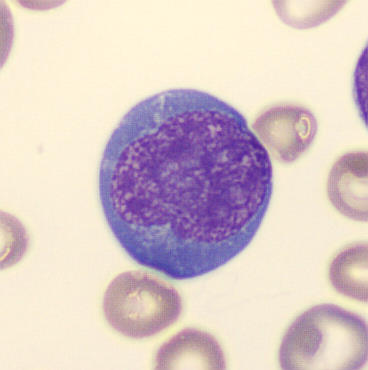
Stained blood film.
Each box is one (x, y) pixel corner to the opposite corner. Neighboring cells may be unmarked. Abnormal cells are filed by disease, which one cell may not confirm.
Hyperbasophilic/activated lymphocyte: (95, 84) to (276, 280)